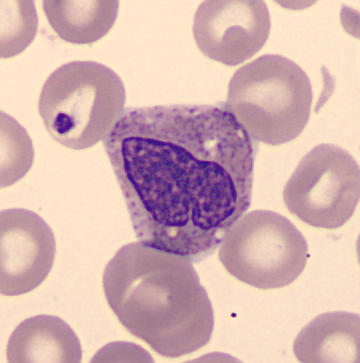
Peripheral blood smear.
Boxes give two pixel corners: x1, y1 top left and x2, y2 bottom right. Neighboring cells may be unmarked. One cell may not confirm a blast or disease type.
x1=103 y1=100 x2=254 y2=258: metamyelocyte